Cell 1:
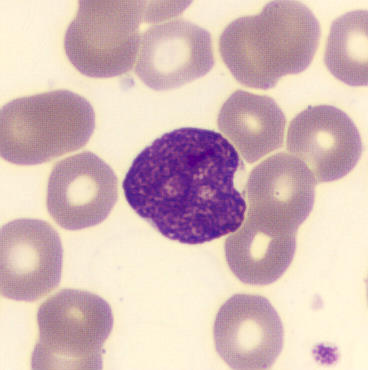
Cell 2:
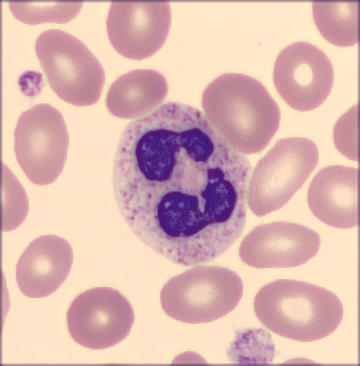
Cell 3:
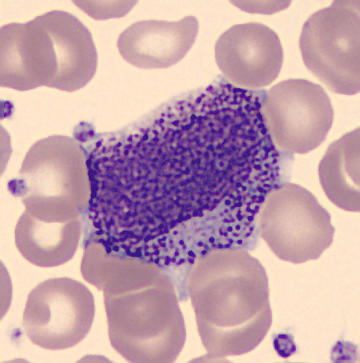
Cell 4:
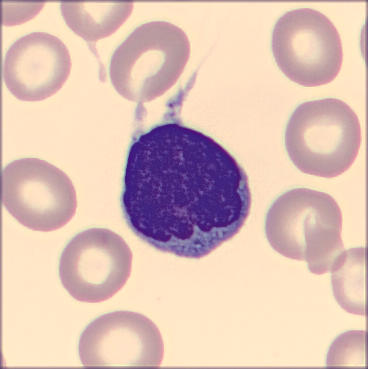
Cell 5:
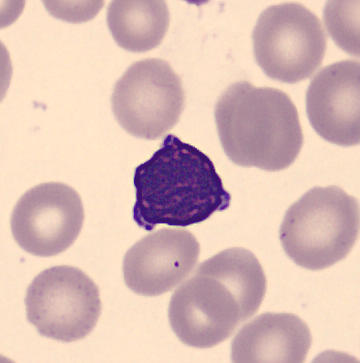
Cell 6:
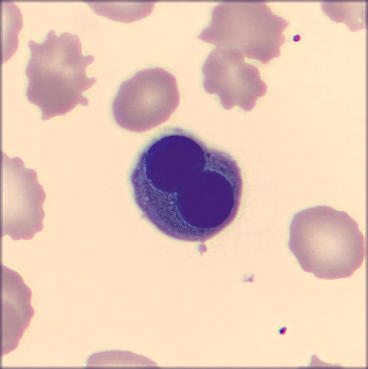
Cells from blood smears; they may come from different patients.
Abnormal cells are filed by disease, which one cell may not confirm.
Cell 1: myeloblast
Cell 2: neutrophil
Cell 3: promyelocyte
Cell 4: Sézary cell
Cell 5: Sézary cell
Cell 6: erythroblast